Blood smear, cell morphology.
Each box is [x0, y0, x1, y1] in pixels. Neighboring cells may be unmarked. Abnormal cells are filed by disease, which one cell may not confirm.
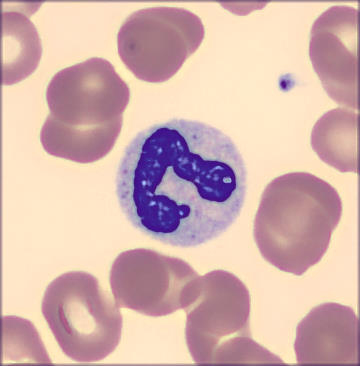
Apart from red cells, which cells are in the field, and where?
Neutrophil: [115, 115, 249, 248]